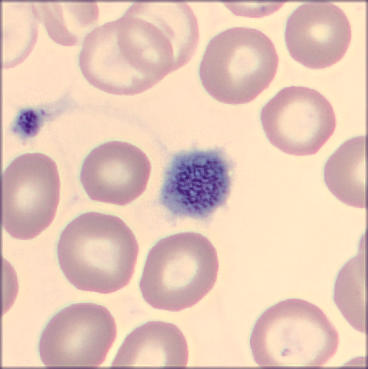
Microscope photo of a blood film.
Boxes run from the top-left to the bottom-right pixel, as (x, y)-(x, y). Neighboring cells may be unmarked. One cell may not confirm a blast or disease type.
(155, 143)-(235, 221): giant platelet